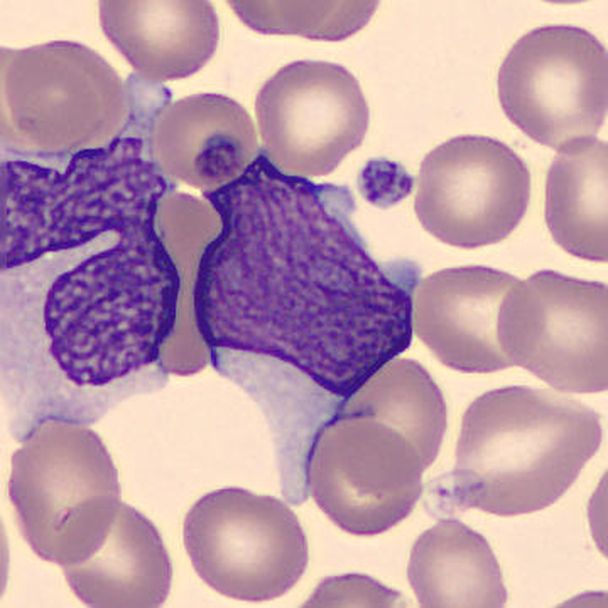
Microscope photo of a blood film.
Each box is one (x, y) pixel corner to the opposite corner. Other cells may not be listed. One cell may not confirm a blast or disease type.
Myeloblast: (181, 147) to (416, 478)